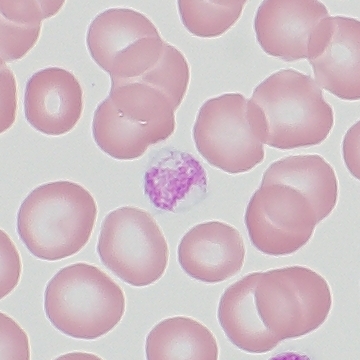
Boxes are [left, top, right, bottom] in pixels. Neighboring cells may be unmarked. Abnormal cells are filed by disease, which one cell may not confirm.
Stained blood film.
Giant platelet: [140, 148, 209, 213]